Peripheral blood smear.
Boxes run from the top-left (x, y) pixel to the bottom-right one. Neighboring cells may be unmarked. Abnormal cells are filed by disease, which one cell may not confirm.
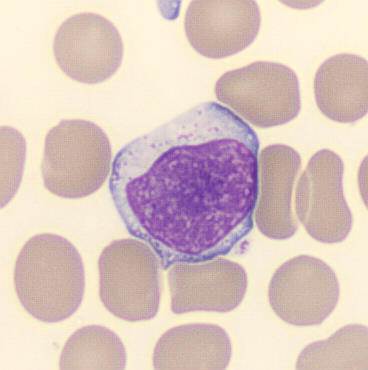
(108, 102) to (262, 271): hyperbasophilic/activated lymphocyte